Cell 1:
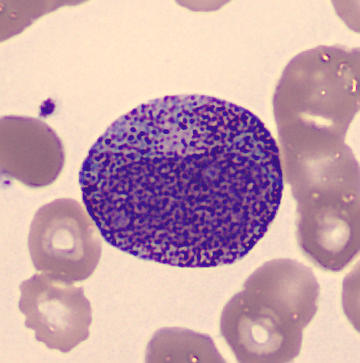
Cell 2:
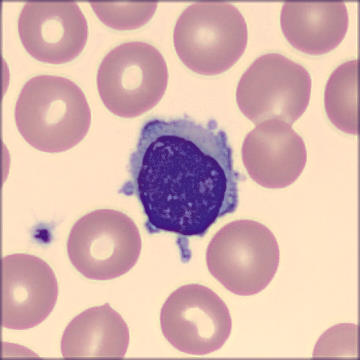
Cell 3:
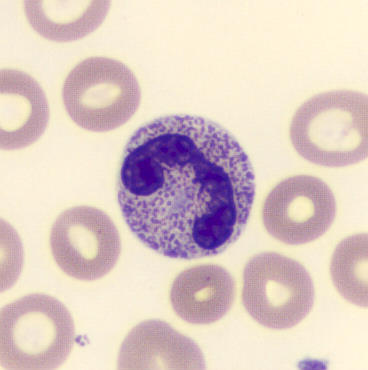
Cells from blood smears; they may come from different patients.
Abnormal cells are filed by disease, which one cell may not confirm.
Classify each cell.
Cell 1: promyelocyte
Cell 2: large granular lymphocyte
Cell 3: neutrophil